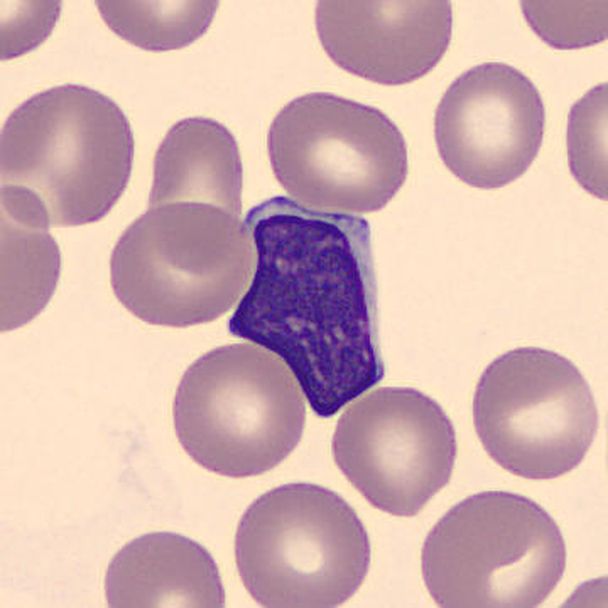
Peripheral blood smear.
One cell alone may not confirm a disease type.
The cell is a chronic lymphocytic leukemia cell.